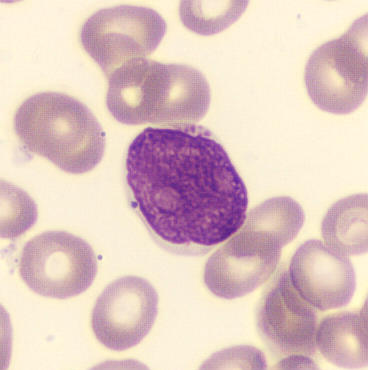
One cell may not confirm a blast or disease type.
Peripheral blood smear.
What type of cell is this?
The cell is a lymphoblast.